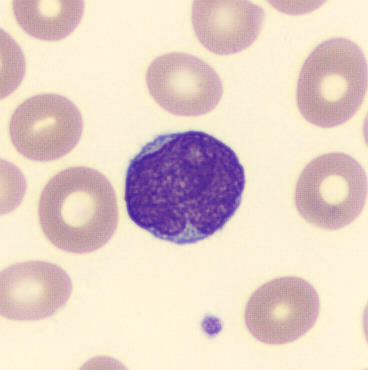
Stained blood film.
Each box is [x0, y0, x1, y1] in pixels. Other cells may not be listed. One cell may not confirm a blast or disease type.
[121, 127, 247, 246]: mantle cell lymphoma cell